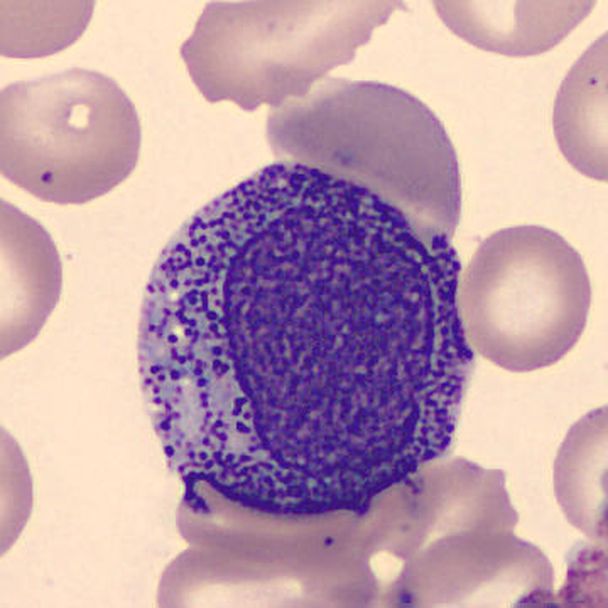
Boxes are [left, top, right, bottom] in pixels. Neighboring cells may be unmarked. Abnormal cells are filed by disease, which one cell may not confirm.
Microscope photo of a blood film.
Promyelocyte: [133, 146, 476, 551]